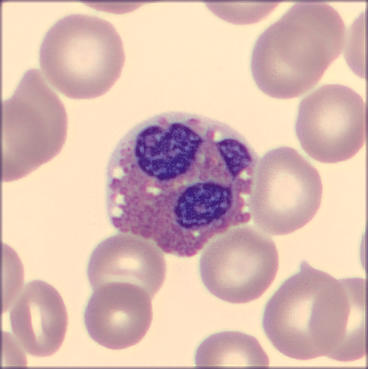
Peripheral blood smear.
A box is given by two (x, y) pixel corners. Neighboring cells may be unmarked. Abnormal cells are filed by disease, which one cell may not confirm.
Eosinophil: (103, 107)-(255, 259)